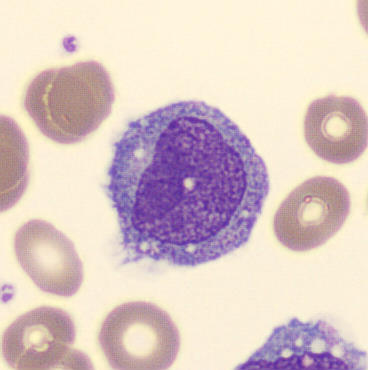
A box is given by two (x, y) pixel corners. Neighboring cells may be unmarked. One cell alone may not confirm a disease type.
Peripheral blood smear.
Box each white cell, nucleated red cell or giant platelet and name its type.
Monoblast: (100, 97)-(273, 275)
Monoblast: (214, 314)-(367, 369)